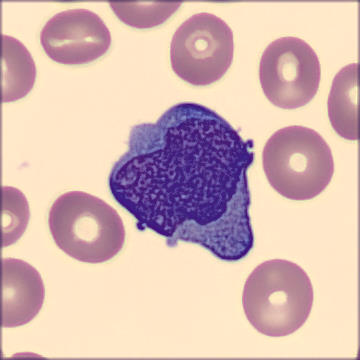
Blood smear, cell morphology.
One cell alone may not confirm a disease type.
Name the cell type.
Acute promyelocytic leukemia (AML-M3) cell.